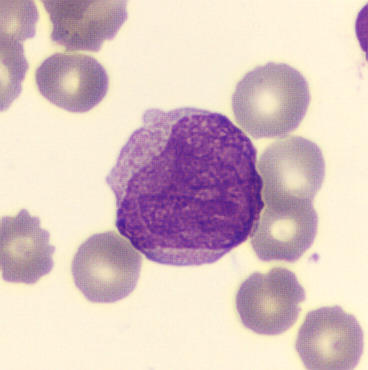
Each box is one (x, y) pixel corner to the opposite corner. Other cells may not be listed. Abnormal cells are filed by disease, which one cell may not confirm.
Microscope photo of a blood film.
(106, 105) to (265, 268): acute promyelocytic leukemia (AML-M3) cell
(353, 0) to (368, 85): acute promyelocytic leukemia (AML-M3) cell